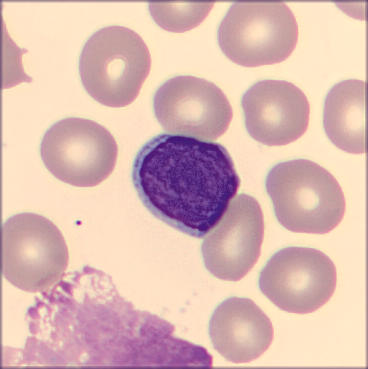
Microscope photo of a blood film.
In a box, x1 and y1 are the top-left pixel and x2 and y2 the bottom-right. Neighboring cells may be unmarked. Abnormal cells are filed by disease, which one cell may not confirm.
Lysed cell: x1=11 y1=246 x2=205 y2=369
Chronic lymphocytic leukemia cell: x1=129 y1=131 x2=240 y2=238